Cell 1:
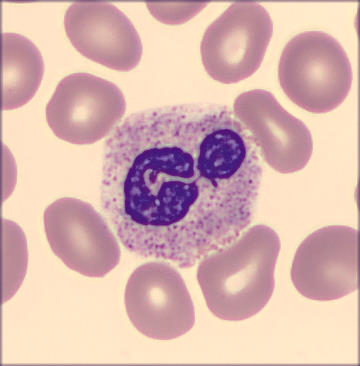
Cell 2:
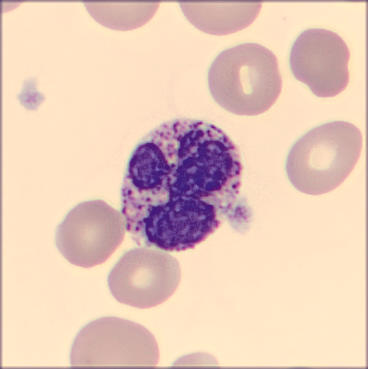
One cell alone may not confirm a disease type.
Cells from blood smears; they may come from different patients.
Cell 1: neutrophil
Cell 2: basophil